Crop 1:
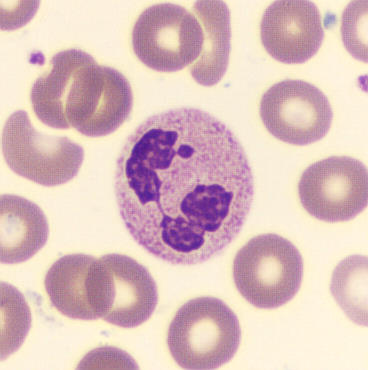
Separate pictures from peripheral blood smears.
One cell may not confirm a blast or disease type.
Neutrophil.
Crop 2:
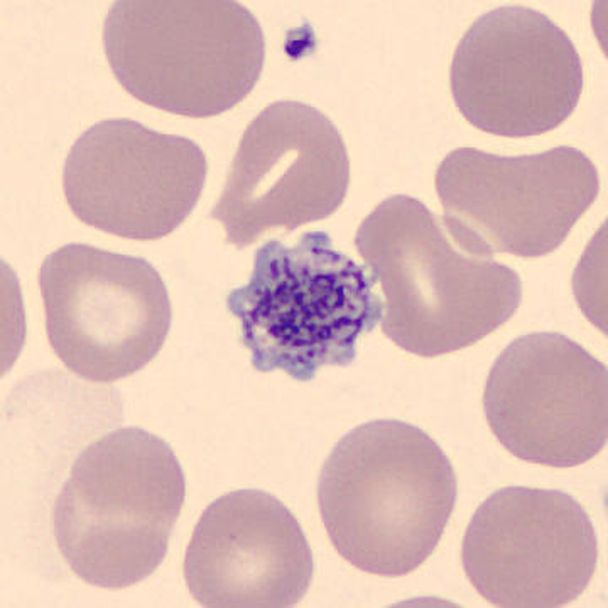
Giant platelet.
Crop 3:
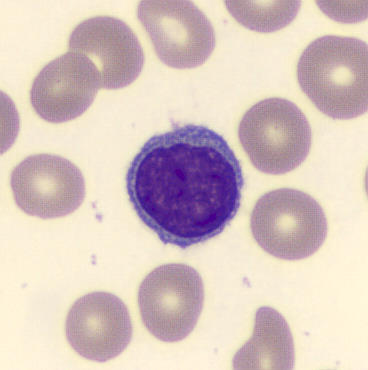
Lymphocyte.
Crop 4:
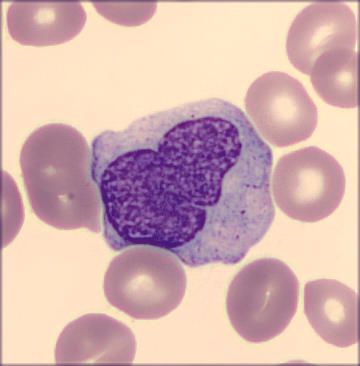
Monocyte.